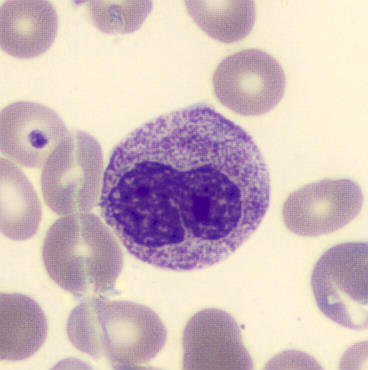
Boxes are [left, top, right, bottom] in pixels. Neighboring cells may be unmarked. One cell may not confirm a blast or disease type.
Blood smear, cell morphology.
Metamyelocyte: [95, 101, 275, 275]